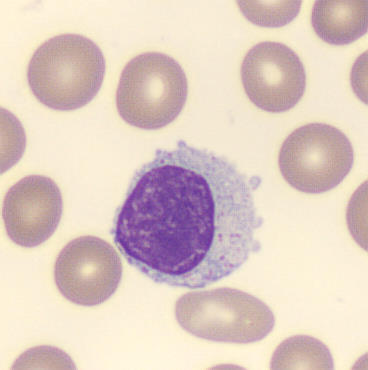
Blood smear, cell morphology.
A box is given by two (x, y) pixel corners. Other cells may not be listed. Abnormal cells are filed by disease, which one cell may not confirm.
(108, 139)-(259, 292): large granular lymphocyte